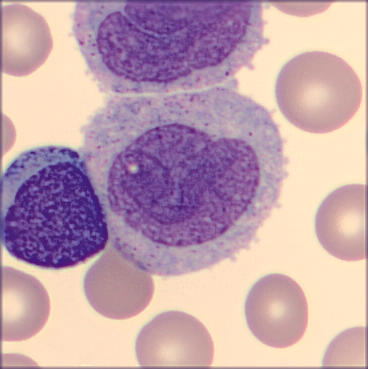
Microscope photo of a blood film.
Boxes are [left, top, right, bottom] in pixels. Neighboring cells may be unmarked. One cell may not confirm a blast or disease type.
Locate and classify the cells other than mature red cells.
Lymphocyte: [3, 143, 105, 276]
Monocyte: [65, 0, 266, 80]
Monocyte: [81, 83, 287, 278]
3 cells are marked: monocyte (2) and lymphocyte (1).